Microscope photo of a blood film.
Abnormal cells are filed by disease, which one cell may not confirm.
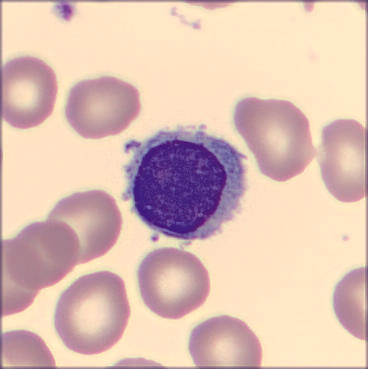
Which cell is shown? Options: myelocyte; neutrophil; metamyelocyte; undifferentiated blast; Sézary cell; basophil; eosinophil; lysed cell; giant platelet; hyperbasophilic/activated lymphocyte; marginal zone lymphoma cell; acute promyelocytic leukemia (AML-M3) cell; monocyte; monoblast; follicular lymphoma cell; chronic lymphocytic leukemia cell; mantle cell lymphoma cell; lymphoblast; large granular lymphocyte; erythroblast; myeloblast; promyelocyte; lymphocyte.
Lymphocyte.